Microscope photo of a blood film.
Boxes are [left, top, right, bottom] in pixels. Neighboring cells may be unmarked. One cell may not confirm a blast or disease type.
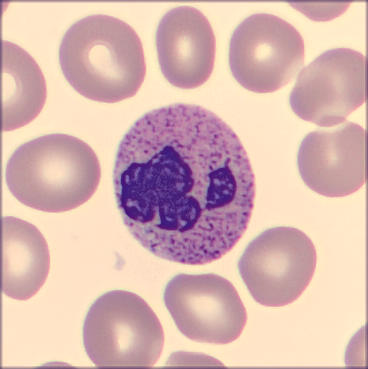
Neutrophil: [111, 103, 258, 267]